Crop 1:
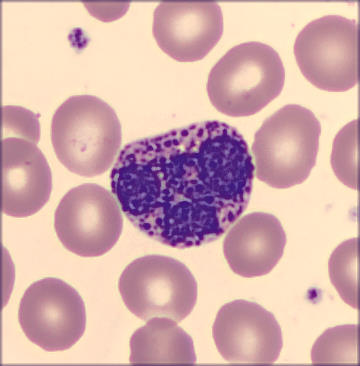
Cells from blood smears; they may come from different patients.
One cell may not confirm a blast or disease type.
Basophil.
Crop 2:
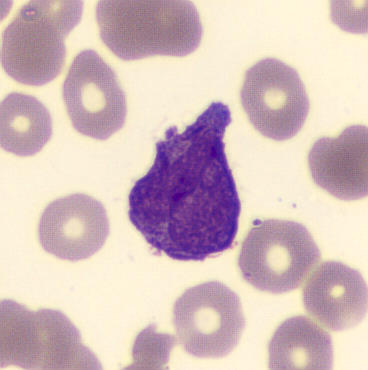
Acute promyelocytic leukemia (AML-M3) cell.
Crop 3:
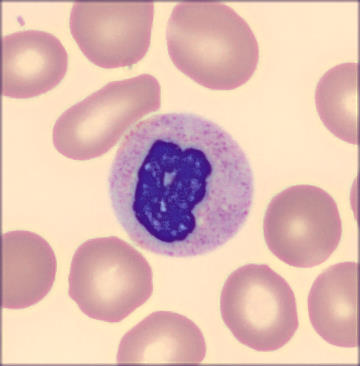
Neutrophil.
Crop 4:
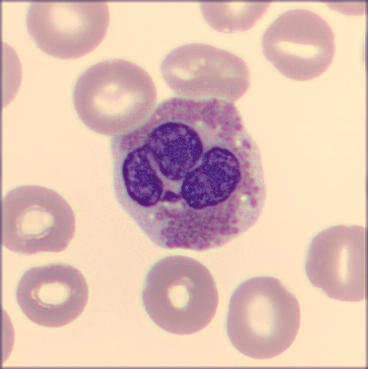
Eosinophil.
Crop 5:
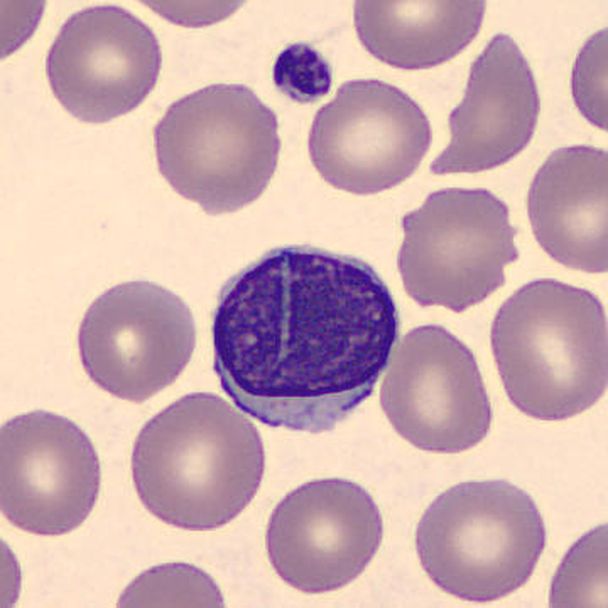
Lymphocyte.
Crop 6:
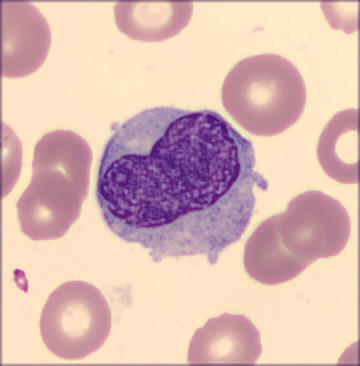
Monocyte.
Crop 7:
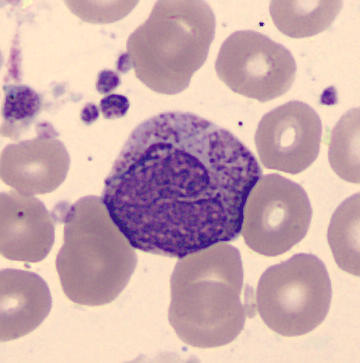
Myelocyte.
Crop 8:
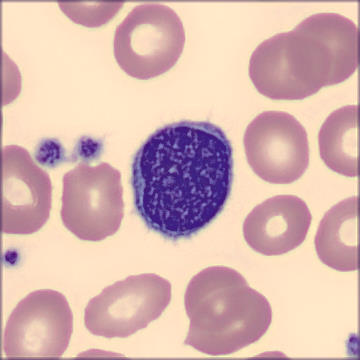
Lymphocyte.